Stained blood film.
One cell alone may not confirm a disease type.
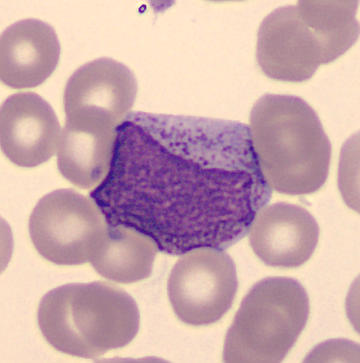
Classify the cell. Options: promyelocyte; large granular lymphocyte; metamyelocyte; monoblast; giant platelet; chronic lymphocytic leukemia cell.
Promyelocyte.